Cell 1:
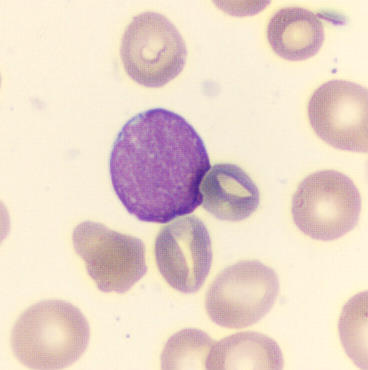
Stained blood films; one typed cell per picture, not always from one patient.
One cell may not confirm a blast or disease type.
Lymphoblast.
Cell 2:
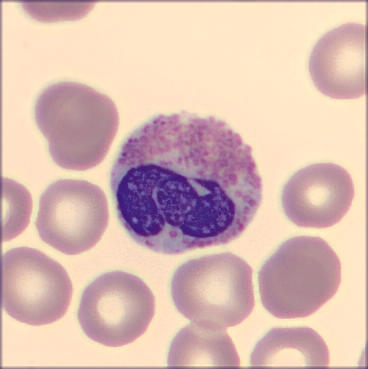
Eosinophil.
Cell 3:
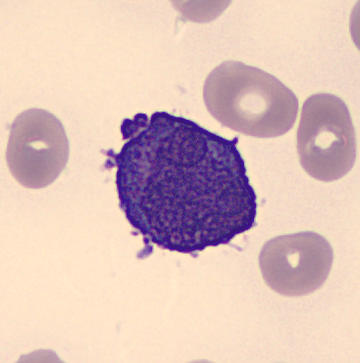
Acute promyelocytic leukemia (AML-M3) cell.
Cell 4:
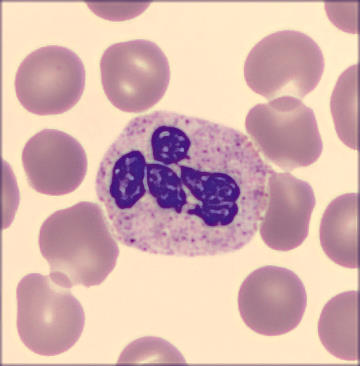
Neutrophil.